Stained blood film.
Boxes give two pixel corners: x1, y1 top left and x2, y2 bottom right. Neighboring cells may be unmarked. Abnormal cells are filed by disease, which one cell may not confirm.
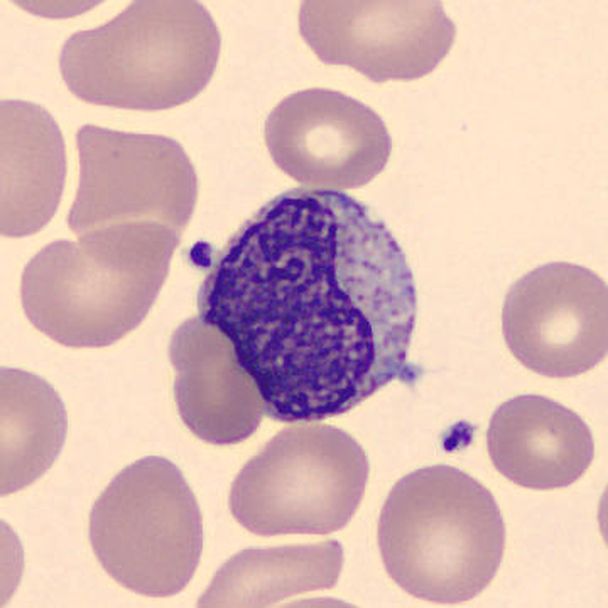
Metamyelocyte: x1=197 y1=185 x2=424 y2=426